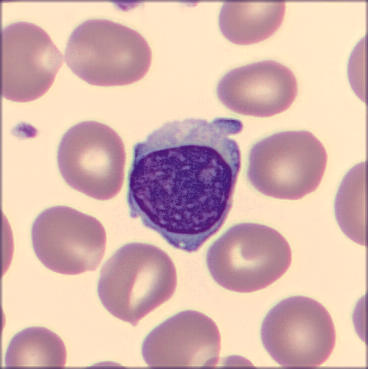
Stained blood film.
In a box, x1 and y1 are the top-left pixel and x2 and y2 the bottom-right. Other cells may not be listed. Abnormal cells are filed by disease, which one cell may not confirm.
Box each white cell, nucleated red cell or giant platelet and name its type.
Lymphocyte: x1=126 y1=115 x2=242 y2=253